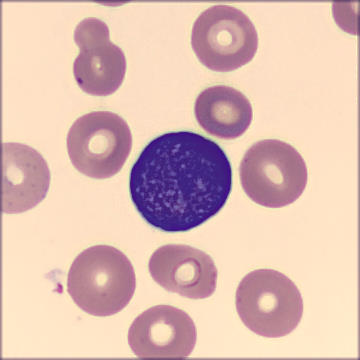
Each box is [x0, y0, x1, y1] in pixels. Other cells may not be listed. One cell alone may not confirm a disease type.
Peripheral blood smear.
[127, 129, 234, 233]: lymphoblast